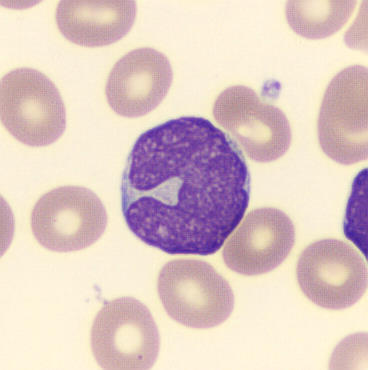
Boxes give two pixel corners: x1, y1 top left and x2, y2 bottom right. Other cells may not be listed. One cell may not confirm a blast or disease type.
Microscope photo of a blood film.
x1=127 y1=112 x2=263 y2=257: monocyte